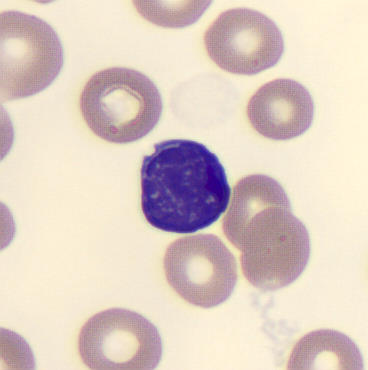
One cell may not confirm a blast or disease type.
Blood smear, cell morphology.
Cell type: lymphoblast.